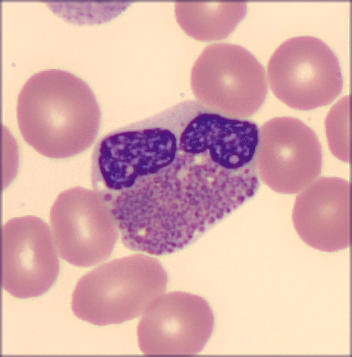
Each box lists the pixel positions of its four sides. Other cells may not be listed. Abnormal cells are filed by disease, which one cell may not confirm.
Blood smear, cell morphology.
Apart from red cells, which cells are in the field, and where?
Eosinophil: left=35, top=1, right=141, bottom=26
Eosinophil: left=93, top=98, right=264, bottom=257